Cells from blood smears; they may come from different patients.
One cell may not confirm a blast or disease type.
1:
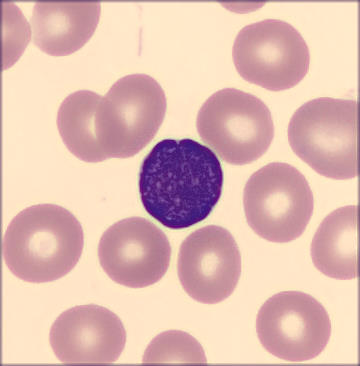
Follicular lymphoma cell.
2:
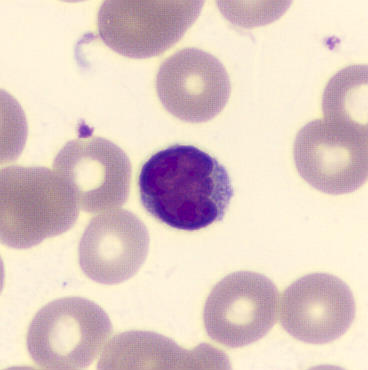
Sézary cell.
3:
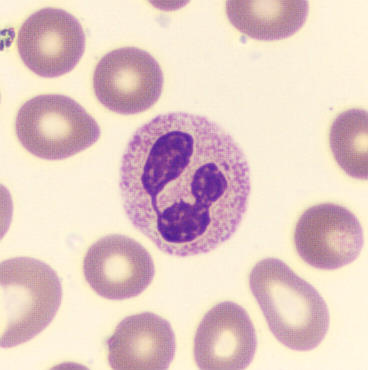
Neutrophil.
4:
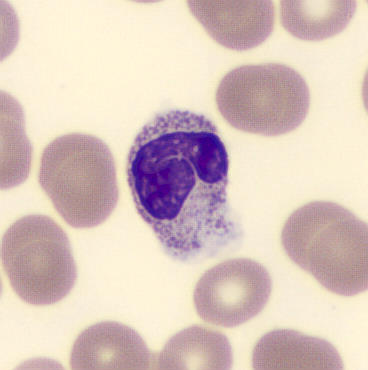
Neutrophil.
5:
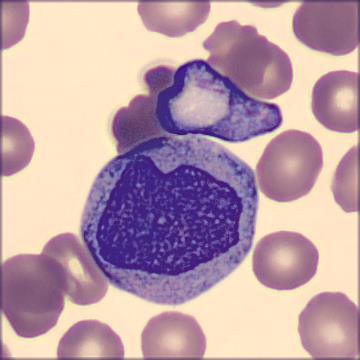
Acute promyelocytic leukemia (AML-M3) cell.
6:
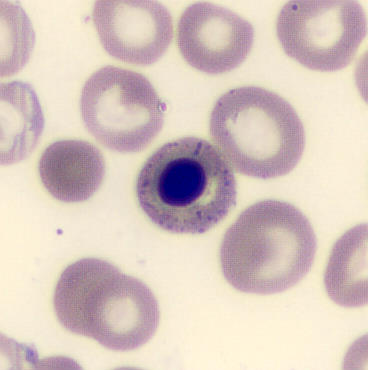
Erythroblast.
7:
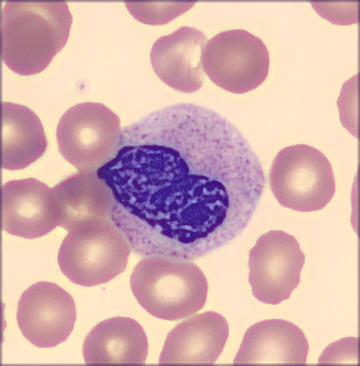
Metamyelocyte.
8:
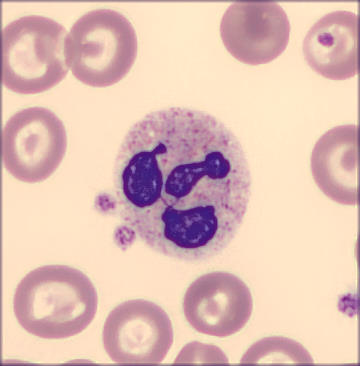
Neutrophil.